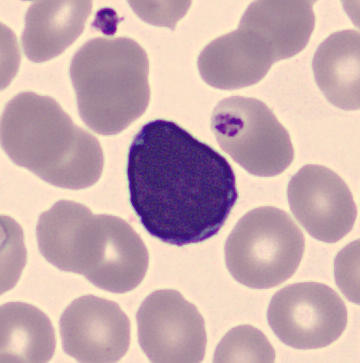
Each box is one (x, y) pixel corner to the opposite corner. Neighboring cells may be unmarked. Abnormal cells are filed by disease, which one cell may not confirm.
Blood smear, cell morphology.
Sézary cell: (125, 118) to (237, 245)